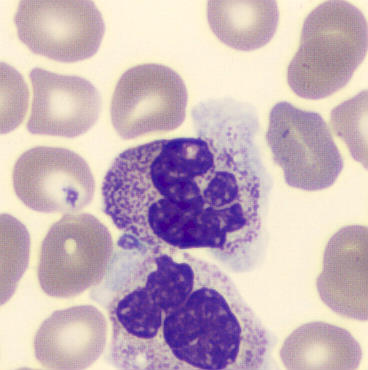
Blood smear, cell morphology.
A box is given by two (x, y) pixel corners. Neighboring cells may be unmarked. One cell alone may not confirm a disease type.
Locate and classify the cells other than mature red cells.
Neutrophil: (97, 100)-(276, 278)
Neutrophil: (103, 247)-(272, 370)